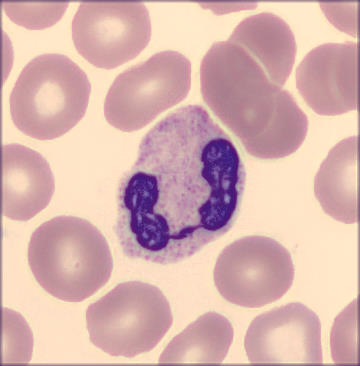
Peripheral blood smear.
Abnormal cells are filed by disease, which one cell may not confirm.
Neutrophil.